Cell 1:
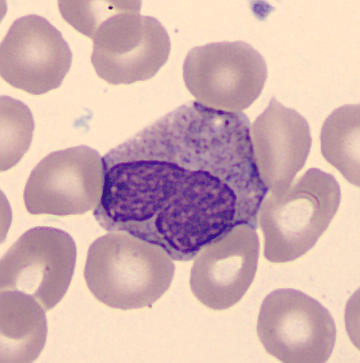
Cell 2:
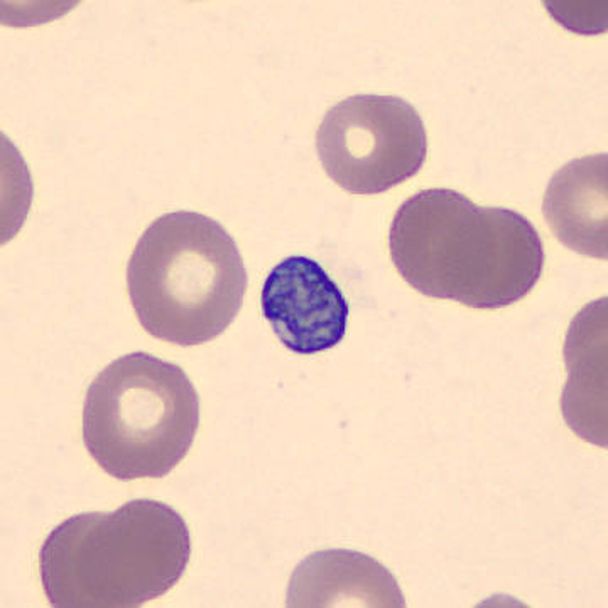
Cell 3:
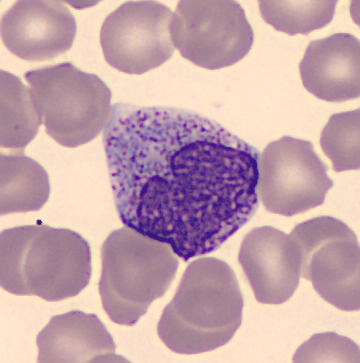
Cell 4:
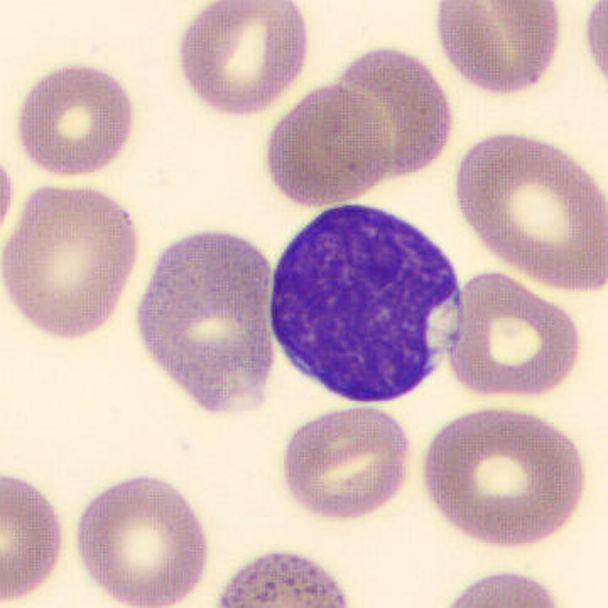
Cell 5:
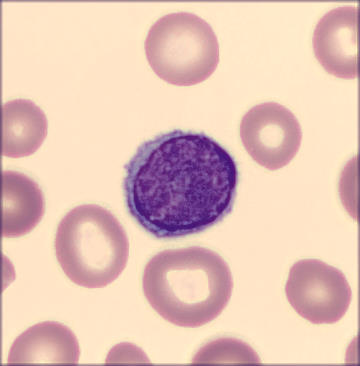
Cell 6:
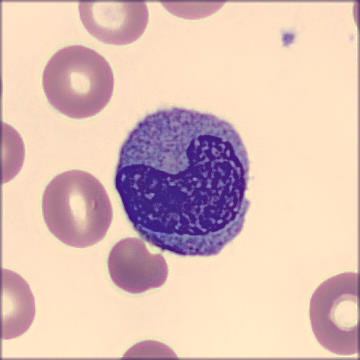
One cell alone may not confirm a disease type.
Separate pictures from peripheral blood smears.
Cell 1: metamyelocyte
Cell 2: giant platelet
Cell 3: metamyelocyte
Cell 4: undifferentiated blast
Cell 5: chronic lymphocytic leukemia cell
Cell 6: monocyte